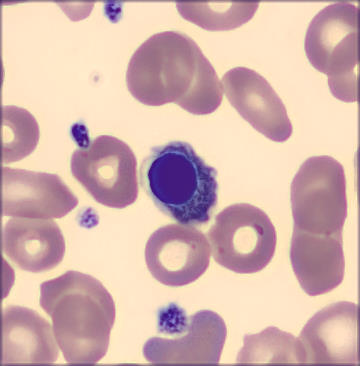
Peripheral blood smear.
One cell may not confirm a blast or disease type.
This is an erythroblast.